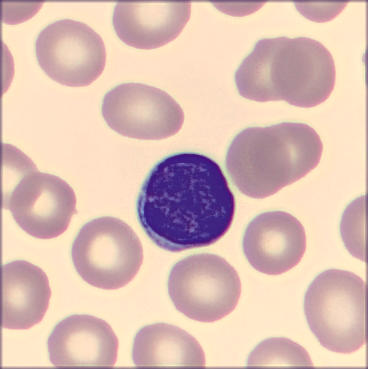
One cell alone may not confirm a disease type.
Peripheral blood smear.
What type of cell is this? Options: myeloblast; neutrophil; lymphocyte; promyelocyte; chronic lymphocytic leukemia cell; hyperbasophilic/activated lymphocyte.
This is a chronic lymphocytic leukemia cell.